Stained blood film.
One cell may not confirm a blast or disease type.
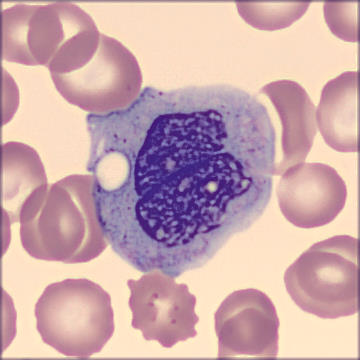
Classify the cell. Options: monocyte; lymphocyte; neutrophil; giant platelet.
The cell is a monocyte.